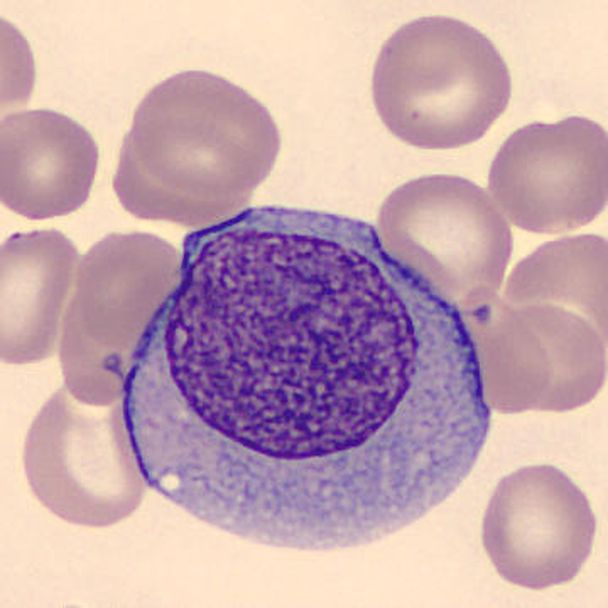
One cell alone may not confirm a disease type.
Peripheral blood smear.
The cell is a myeloblast.